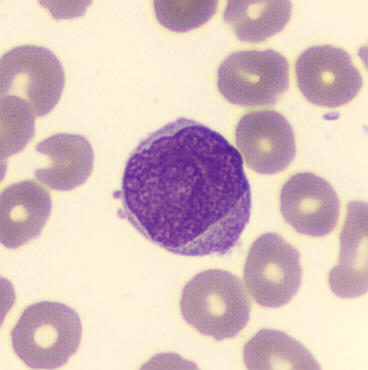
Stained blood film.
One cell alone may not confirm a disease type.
Cell type: acute promyelocytic leukemia (AML-M3) cell.